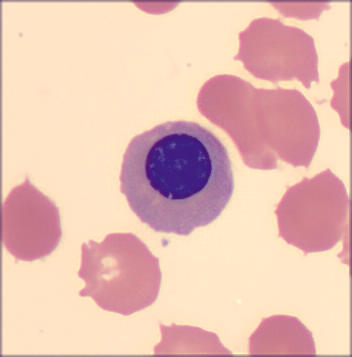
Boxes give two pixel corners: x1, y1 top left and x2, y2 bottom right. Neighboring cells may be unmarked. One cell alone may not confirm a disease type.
Stained blood film.
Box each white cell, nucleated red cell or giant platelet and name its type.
Erythroblast: x1=121 y1=118 x2=233 y2=234